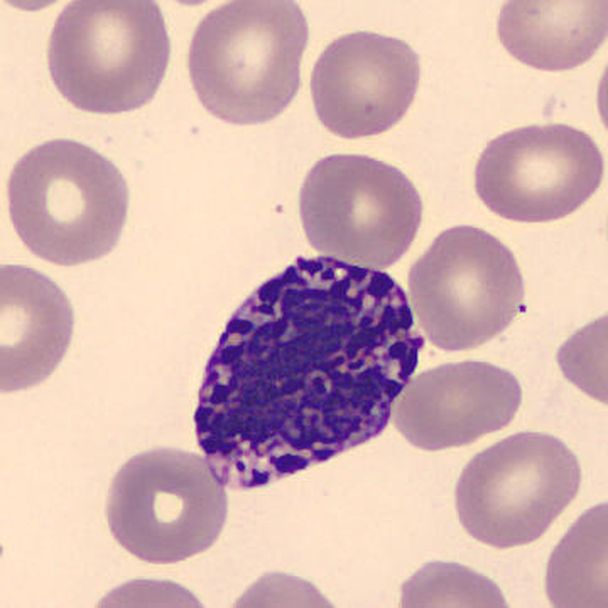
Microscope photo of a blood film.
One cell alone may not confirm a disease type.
The cell is a basophil.